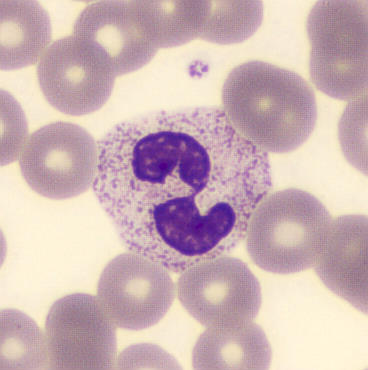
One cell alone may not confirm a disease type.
Stained blood film.
The cell is a neutrophil.